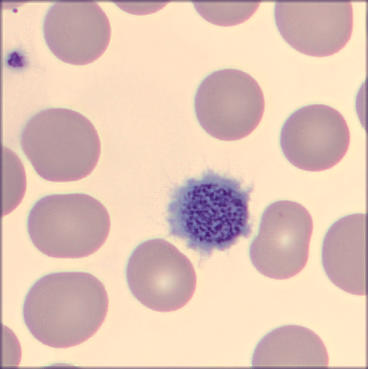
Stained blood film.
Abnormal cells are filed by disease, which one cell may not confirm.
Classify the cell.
Giant platelet.